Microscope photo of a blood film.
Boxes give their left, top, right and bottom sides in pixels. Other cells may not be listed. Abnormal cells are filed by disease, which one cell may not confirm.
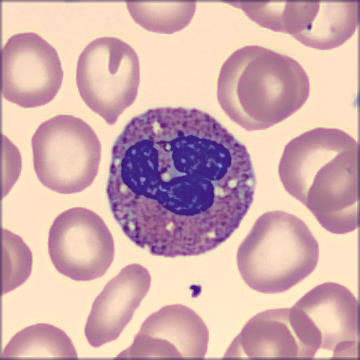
left=105, top=104, right=258, bottom=259: eosinophil